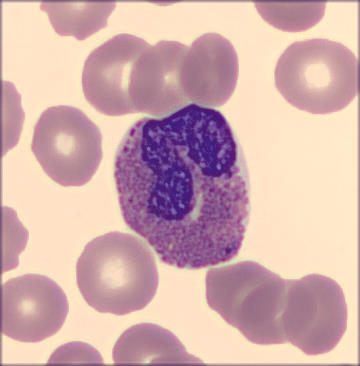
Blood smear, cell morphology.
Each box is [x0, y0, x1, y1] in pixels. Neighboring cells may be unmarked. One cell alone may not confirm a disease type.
Eosinophil: [111, 103, 253, 270]